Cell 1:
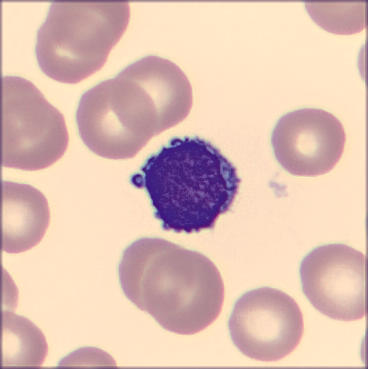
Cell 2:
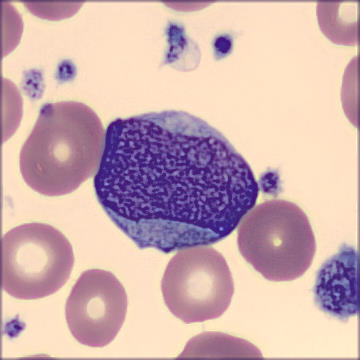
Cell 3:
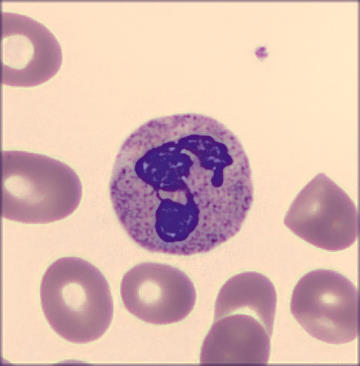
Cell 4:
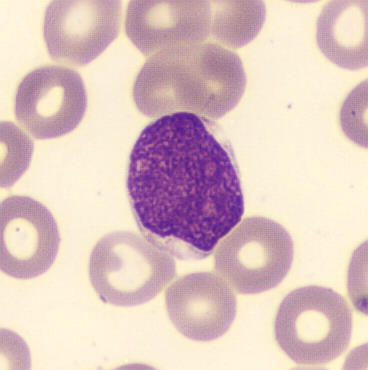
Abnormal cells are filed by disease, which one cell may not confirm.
Stained blood films; one typed cell per picture, not always from one patient.
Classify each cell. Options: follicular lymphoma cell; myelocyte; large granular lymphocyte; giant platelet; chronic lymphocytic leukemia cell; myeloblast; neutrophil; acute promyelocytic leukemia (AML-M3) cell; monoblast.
Cell 1: chronic lymphocytic leukemia cell
Cell 2: myeloblast
Cell 3: neutrophil
Cell 4: myeloblast or monoblast (labeled differently on repeated readings)